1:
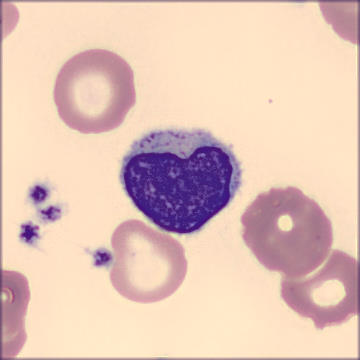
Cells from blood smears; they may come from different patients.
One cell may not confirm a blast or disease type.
Large granular lymphocyte.
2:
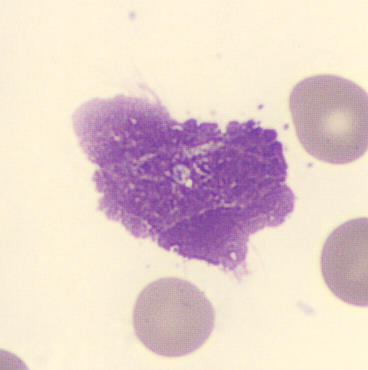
Lysed cell.